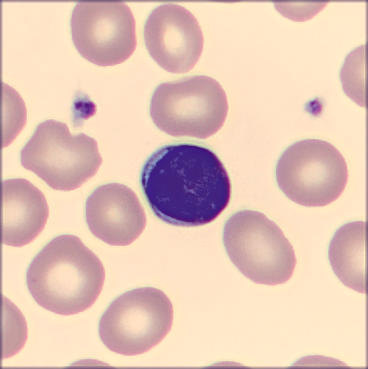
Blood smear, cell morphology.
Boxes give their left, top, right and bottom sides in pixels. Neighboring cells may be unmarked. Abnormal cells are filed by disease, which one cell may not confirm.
left=138, top=140, right=231, bottom=226: chronic lymphocytic leukemia cell